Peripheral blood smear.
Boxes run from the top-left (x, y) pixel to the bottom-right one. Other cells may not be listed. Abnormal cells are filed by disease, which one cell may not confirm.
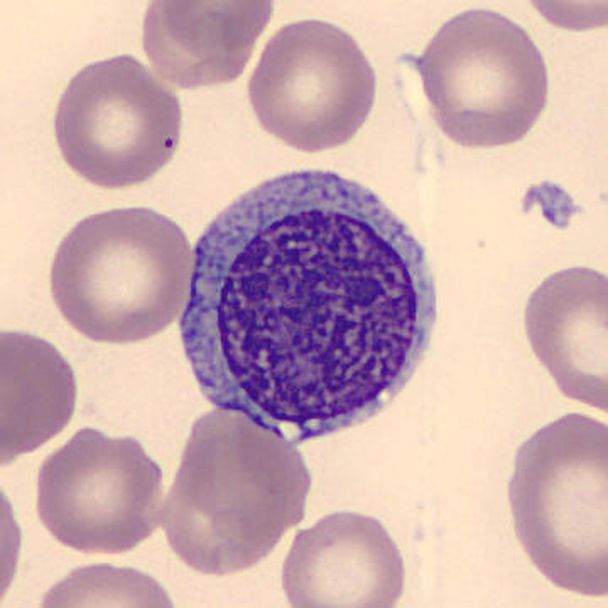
(177, 169) to (441, 443): monoblast